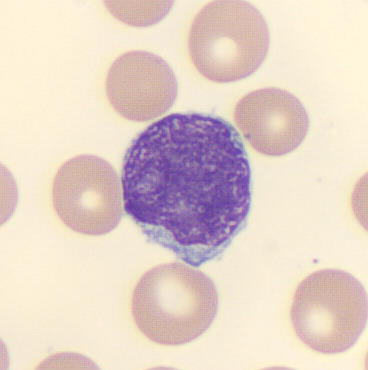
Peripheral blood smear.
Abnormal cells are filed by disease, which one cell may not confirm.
This is a lymphoblast.